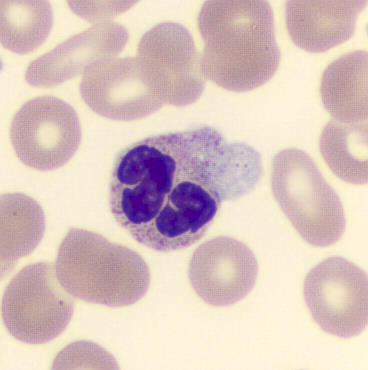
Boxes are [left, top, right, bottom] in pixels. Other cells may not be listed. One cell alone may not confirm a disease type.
Blood smear, cell morphology.
[109, 124, 233, 255]: neutrophil